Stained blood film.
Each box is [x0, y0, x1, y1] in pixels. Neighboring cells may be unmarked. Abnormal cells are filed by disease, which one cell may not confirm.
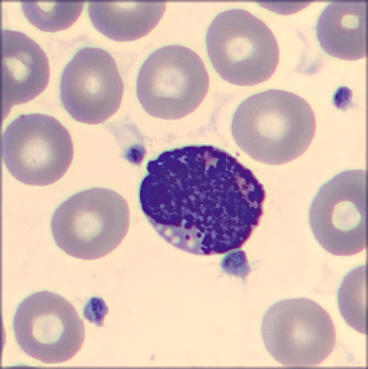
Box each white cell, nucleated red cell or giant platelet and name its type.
Basophil: [137, 140, 265, 257]